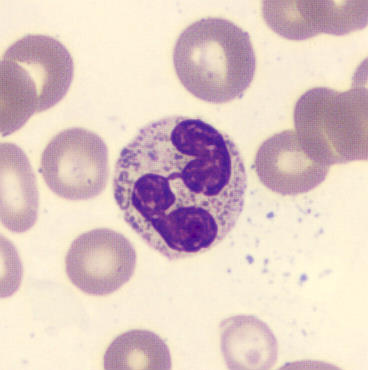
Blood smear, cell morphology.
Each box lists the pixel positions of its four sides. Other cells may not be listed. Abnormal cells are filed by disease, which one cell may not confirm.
Neutrophil: left=110, top=114, right=248, bottom=262